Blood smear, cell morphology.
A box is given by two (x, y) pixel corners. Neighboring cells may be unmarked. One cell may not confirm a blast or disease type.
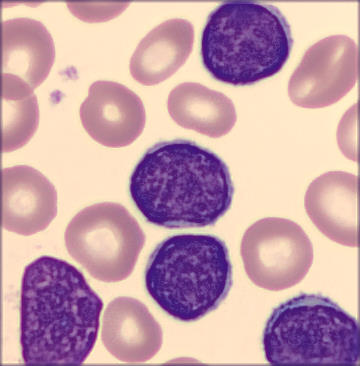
4 cells are marked: chronic lymphocytic leukemia cell (3) and lysed cell (1).
(15, 243)-(86, 366): lysed cell
(127, 136)-(236, 231): chronic lymphocytic leukemia cell
(143, 231)-(232, 320): chronic lymphocytic leukemia cell
(198, 1)-(293, 86): chronic lymphocytic leukemia cell